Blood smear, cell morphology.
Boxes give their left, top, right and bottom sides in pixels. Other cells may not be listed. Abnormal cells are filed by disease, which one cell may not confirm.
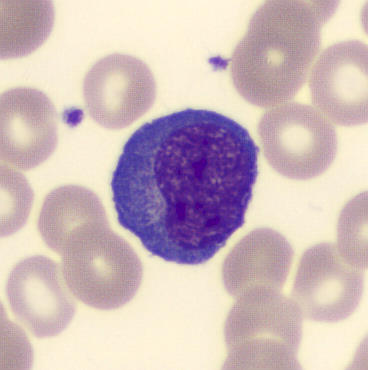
left=109, top=106, right=260, bottom=267: hyperbasophilic/activated lymphocyte